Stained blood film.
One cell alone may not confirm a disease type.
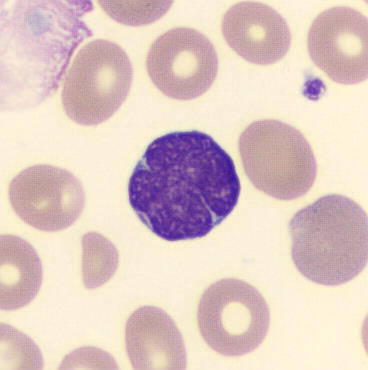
Mantle cell lymphoma cell.